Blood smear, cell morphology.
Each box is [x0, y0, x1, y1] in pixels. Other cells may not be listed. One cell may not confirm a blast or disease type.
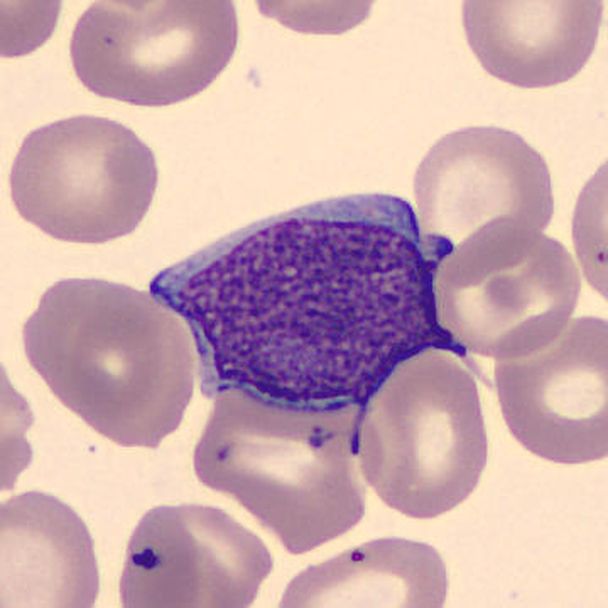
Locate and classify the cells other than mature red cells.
Myeloblast: [154, 194, 438, 423]